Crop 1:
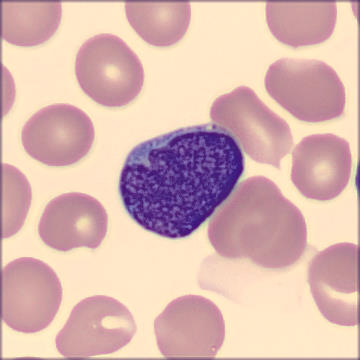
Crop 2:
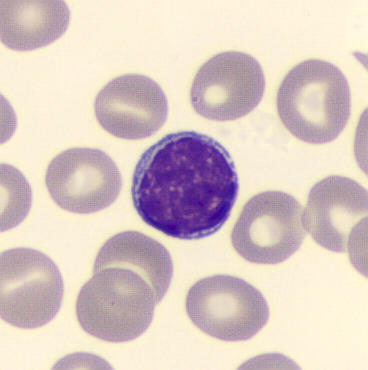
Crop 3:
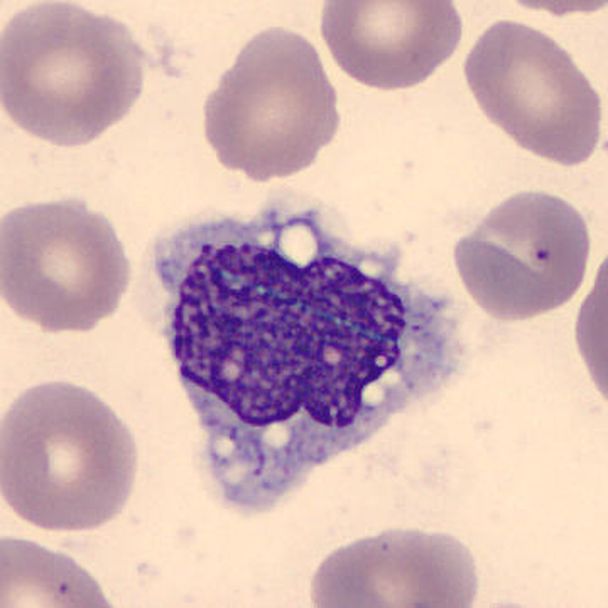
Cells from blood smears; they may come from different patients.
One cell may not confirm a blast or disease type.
Crop 1: undifferentiated blast
Crop 2: chronic lymphocytic leukemia cell
Crop 3: monocyte